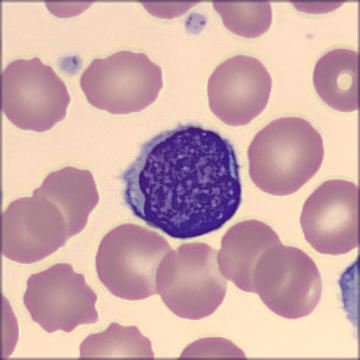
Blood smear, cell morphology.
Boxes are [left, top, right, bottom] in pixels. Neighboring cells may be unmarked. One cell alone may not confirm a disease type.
Chronic lymphocytic leukemia cell: [122, 121, 243, 241]
Chronic lymphocytic leukemia cell: [336, 241, 358, 352]